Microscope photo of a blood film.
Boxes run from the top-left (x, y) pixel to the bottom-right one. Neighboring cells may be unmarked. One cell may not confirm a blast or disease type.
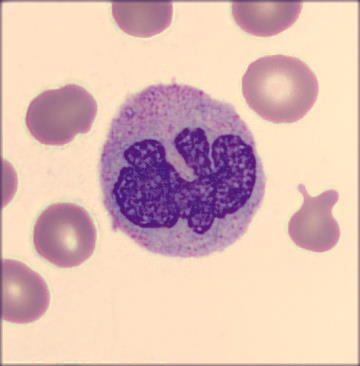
(95, 81) to (267, 258): monocyte